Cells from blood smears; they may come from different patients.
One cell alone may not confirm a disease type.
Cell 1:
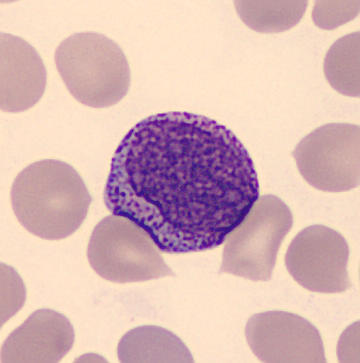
Myelocyte.
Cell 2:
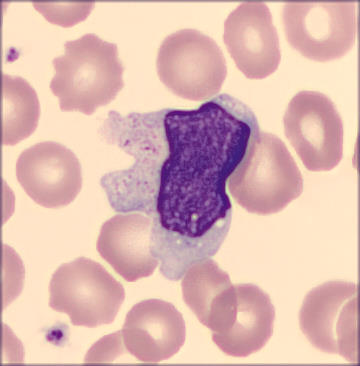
Large granular lymphocyte.